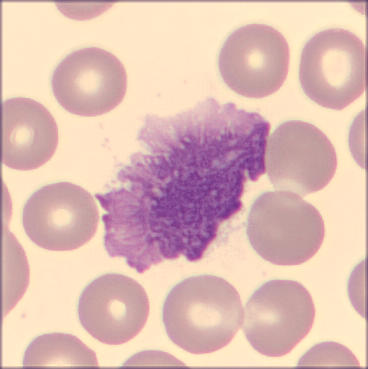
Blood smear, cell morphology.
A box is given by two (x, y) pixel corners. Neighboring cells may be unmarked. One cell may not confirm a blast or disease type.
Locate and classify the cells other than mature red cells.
Lysed cell: (96, 102)-(266, 275)